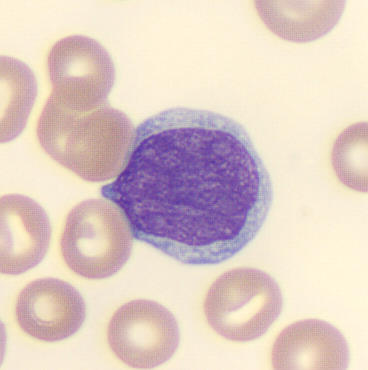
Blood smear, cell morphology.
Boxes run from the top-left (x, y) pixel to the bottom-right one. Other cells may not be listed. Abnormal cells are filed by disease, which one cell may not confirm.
Lymphoblast: (102, 104) to (277, 268)